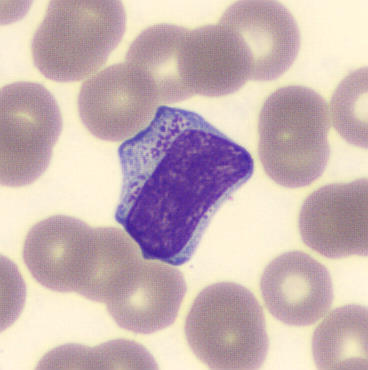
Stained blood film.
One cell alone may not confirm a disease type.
Large granular lymphocyte.